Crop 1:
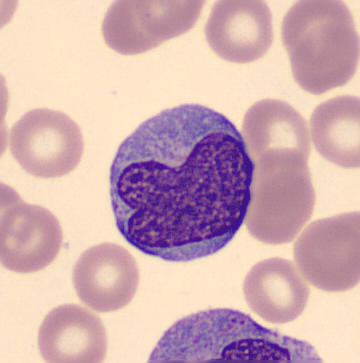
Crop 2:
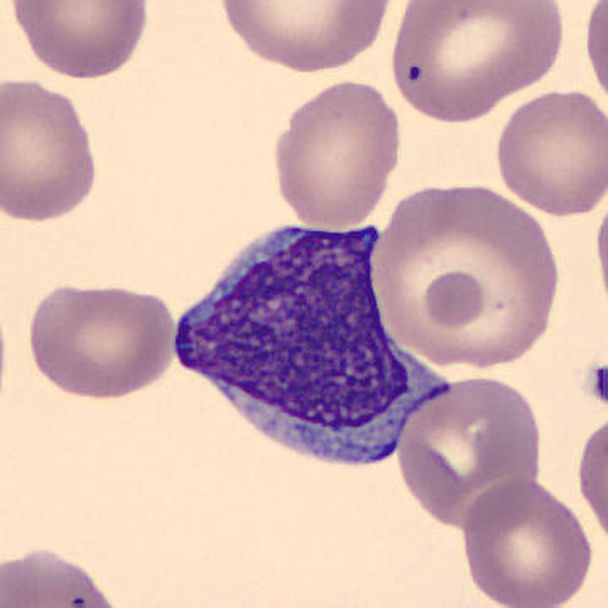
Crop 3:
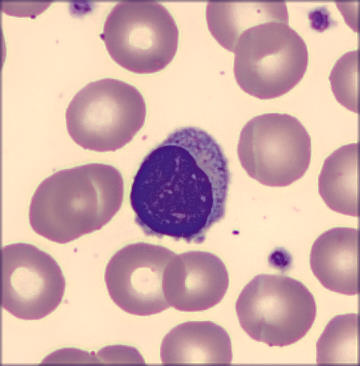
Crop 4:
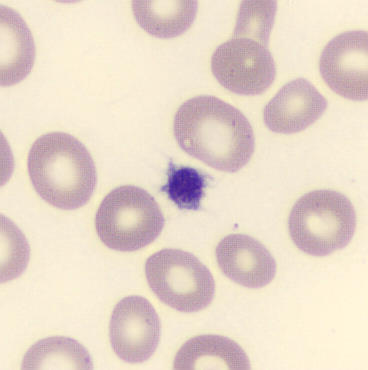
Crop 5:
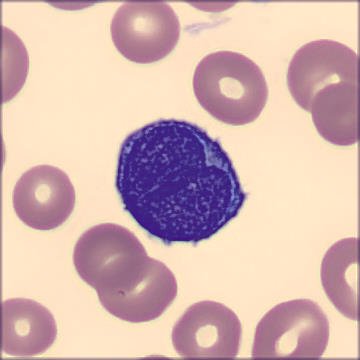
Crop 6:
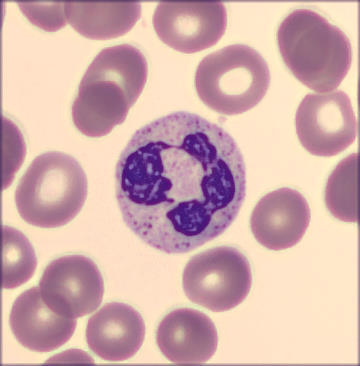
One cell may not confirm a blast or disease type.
Cells from blood smears; they may come from different patients.
Crop 1: hyperbasophilic/activated lymphocyte
Crop 2: myeloblast
Crop 3: large granular lymphocyte
Crop 4: giant platelet
Crop 5: acute promyelocytic leukemia (AML-M3) cell
Crop 6: neutrophil